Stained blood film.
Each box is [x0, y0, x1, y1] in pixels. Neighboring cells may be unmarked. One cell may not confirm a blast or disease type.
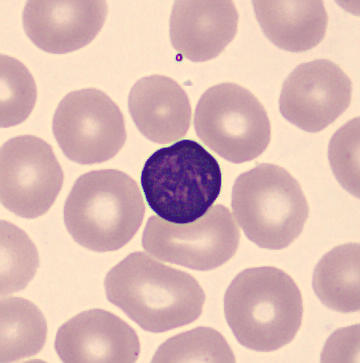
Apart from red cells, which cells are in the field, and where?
Follicular lymphoma cell: [137, 139, 223, 222]